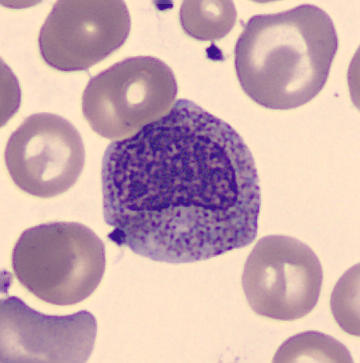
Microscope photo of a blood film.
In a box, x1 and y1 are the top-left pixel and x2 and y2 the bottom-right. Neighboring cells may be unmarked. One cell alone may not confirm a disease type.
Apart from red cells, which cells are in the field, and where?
Myelocyte: x1=100 y1=100 x2=262 y2=266